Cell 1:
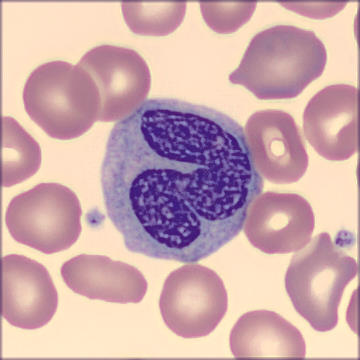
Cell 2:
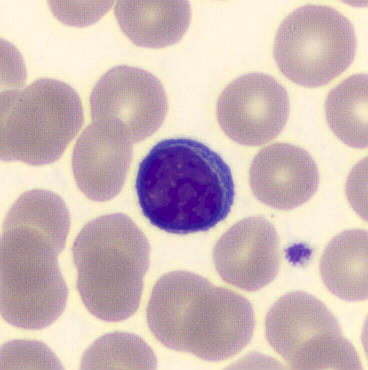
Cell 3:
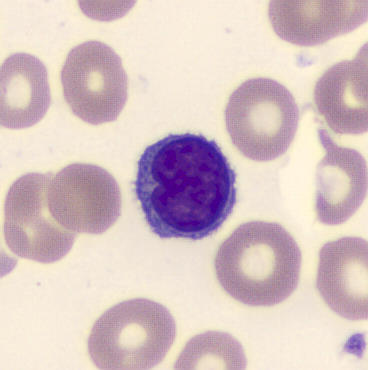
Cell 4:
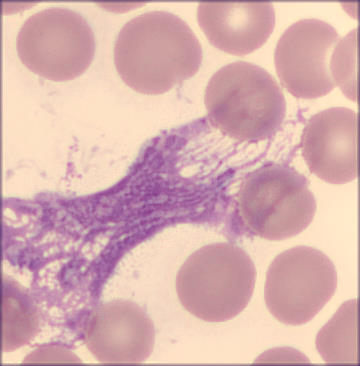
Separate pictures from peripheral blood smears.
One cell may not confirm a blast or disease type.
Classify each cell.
Cell 1: monocyte
Cell 2: lymphocyte
Cell 3: lymphocyte
Cell 4: lysed cell